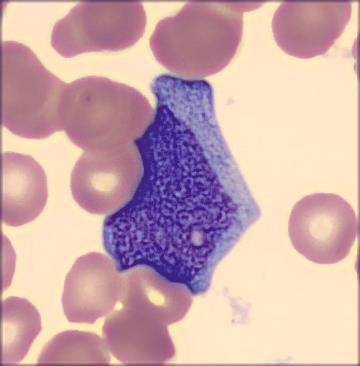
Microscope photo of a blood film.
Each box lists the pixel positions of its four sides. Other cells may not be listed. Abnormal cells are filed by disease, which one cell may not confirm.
Myeloblast: left=101, top=75, right=259, bottom=295